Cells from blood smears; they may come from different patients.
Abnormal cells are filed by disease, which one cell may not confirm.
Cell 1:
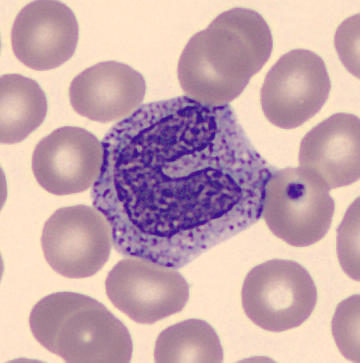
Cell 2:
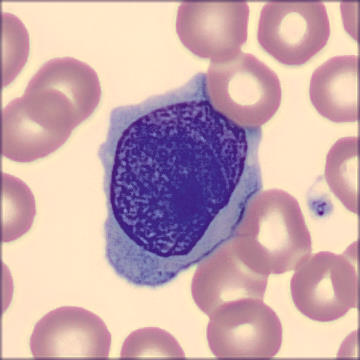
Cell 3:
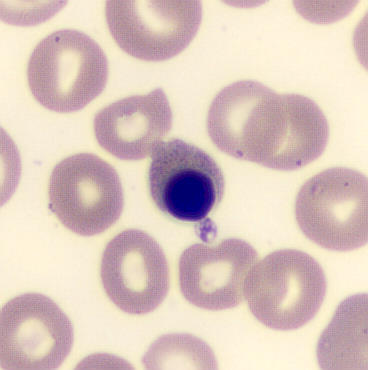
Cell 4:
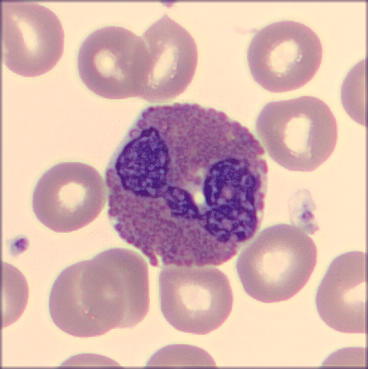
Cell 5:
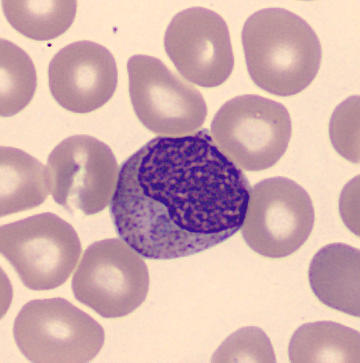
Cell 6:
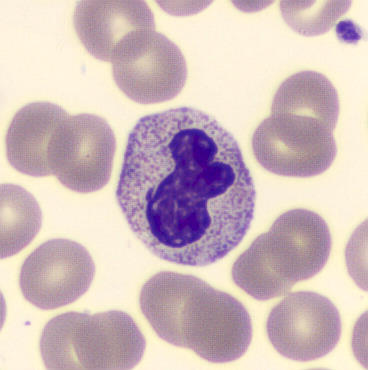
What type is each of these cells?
Cell 1: metamyelocyte
Cell 2: Sézary cell
Cell 3: erythroblast
Cell 4: eosinophil
Cell 5: myelocyte
Cell 6: neutrophil